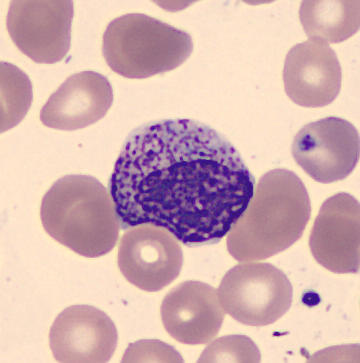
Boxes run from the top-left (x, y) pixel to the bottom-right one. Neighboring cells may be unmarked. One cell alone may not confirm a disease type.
Peripheral blood smear.
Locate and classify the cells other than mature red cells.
Myelocyte: (107, 114) to (254, 246)